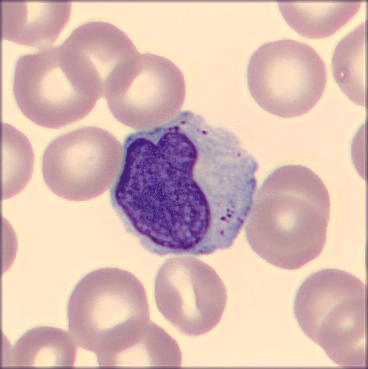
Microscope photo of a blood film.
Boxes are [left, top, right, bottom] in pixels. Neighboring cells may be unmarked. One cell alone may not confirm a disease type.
[108, 108, 257, 258]: large granular lymphocyte